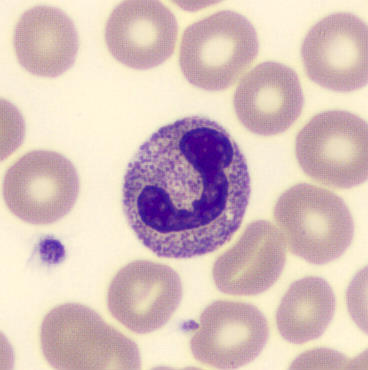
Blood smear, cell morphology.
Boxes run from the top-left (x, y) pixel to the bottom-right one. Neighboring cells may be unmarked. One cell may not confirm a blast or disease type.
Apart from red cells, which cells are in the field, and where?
Neutrophil: (121, 113) to (254, 261)